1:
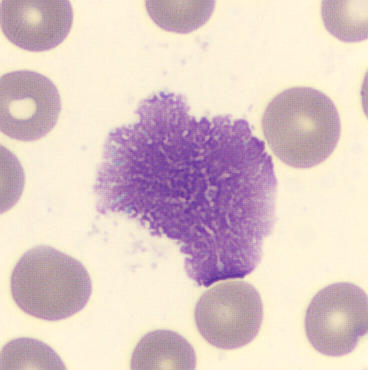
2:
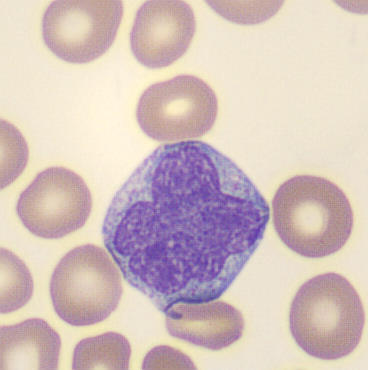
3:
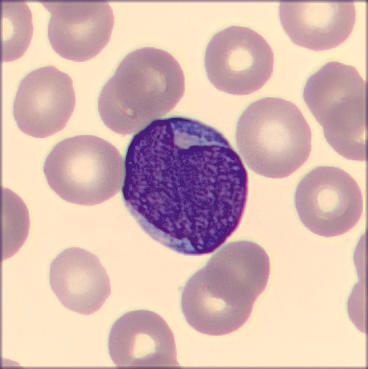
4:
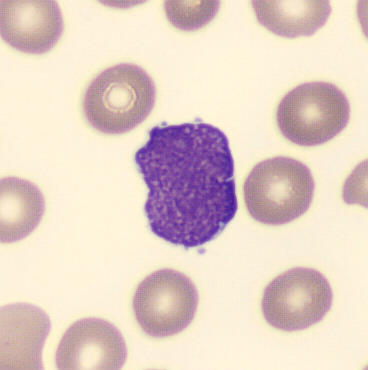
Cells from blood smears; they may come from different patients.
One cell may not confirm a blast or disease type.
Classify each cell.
1: lysed cell
2: monocyte
3: lymphoblast
4: lymphoblast